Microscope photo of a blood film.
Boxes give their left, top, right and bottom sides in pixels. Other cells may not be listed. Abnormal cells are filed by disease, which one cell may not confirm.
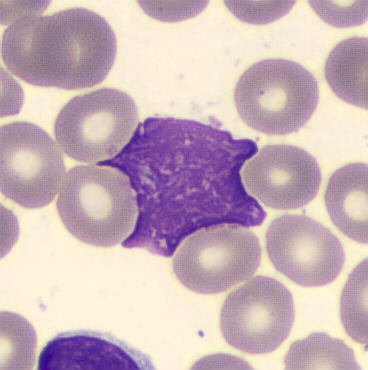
Lysed cell: left=111, top=113, right=264, bottom=258